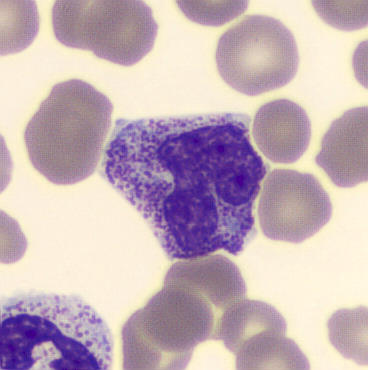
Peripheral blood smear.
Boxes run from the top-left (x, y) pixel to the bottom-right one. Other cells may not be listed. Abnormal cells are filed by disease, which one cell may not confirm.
Metamyelocyte: (102, 107) to (267, 259)